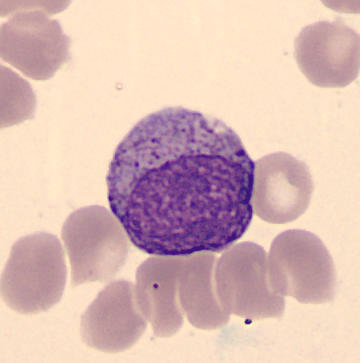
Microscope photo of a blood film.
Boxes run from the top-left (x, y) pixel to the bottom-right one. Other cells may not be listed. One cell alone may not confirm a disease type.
Myelocyte: (103, 102) to (255, 256)